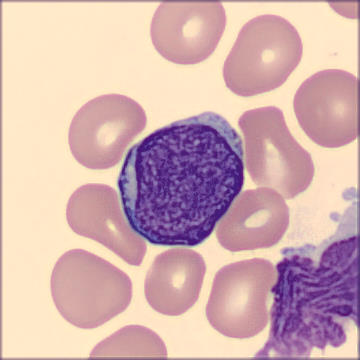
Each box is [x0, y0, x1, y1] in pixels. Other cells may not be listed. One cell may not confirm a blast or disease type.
Peripheral blood smear.
[119, 111, 247, 246]: undifferentiated blast